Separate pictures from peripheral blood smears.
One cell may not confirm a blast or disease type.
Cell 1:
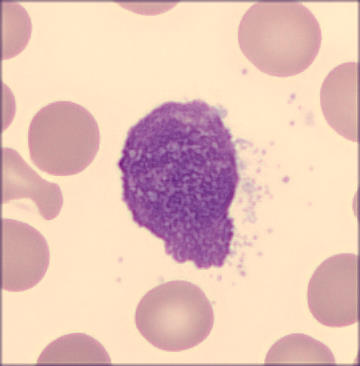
Lysed cell.
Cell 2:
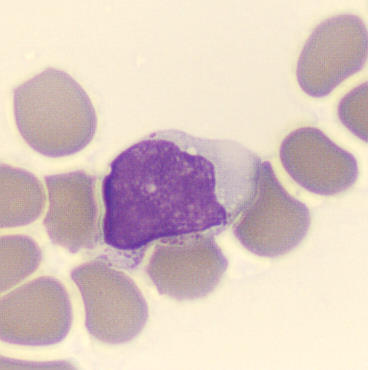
Large granular lymphocyte.
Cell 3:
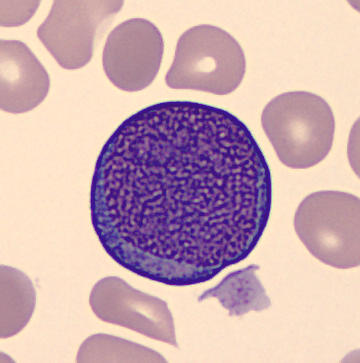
Myeloblast.
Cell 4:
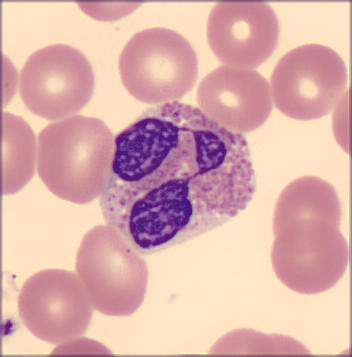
Eosinophil.